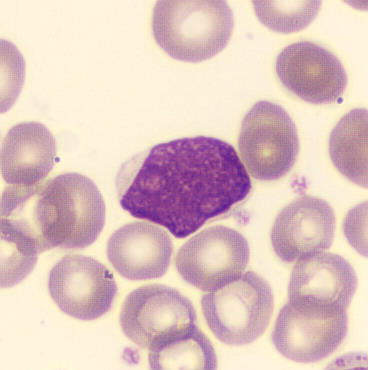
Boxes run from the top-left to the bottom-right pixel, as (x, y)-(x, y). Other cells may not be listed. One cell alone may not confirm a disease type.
Stained blood film.
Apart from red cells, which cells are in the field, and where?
Lymphoblast: (115, 132)-(253, 239)